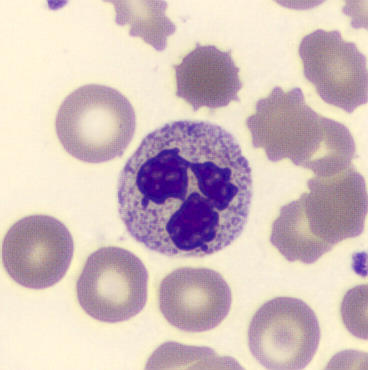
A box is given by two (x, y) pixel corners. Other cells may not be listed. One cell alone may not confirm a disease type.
Peripheral blood smear.
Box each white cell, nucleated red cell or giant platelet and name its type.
Neutrophil: (115, 118)-(256, 261)